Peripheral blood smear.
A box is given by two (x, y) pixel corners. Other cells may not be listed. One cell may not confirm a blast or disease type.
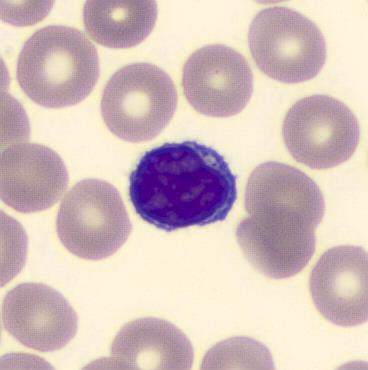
Lymphocyte: (127, 136)-(240, 234)